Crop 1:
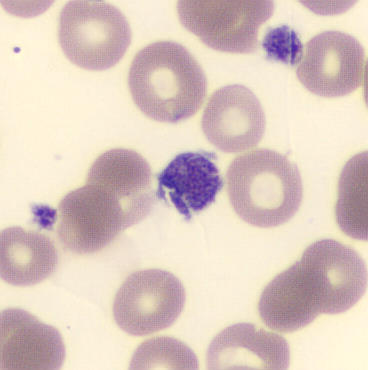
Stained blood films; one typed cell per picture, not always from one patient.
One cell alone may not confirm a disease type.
Giant platelet.
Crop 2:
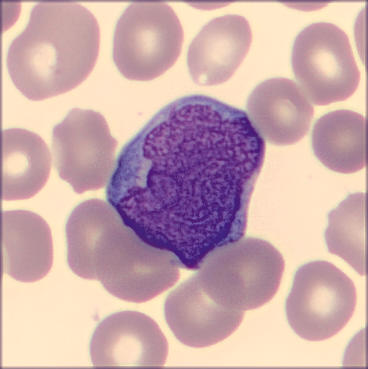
Myeloblast.